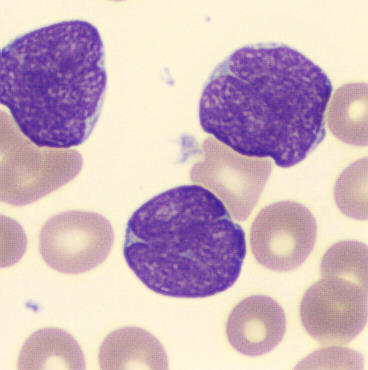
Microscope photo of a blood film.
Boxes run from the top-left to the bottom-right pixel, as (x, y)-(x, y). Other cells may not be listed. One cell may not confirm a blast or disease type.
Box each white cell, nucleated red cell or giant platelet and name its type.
3 cells are marked: mantle cell lymphoma cell (3).
Mantle cell lymphoma cell: (0, 16)-(112, 150)
Mantle cell lymphoma cell: (121, 182)-(248, 302)
Mantle cell lymphoma cell: (198, 40)-(333, 168)